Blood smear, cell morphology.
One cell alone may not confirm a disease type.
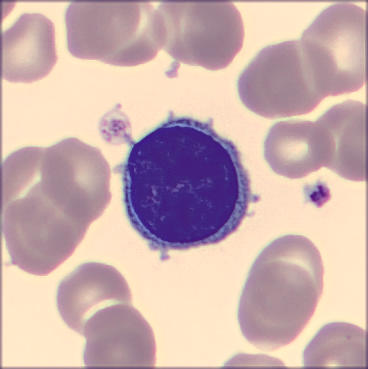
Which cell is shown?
Sézary cell.